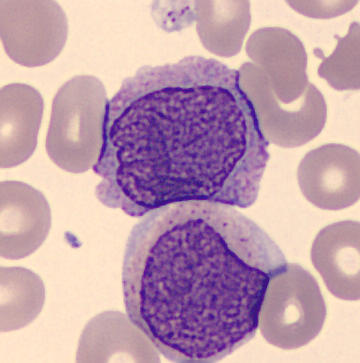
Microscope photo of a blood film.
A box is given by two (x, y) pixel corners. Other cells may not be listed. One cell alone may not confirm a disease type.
Monoblast: (92, 54)-(267, 222)
Monoblast: (119, 197)-(284, 363)